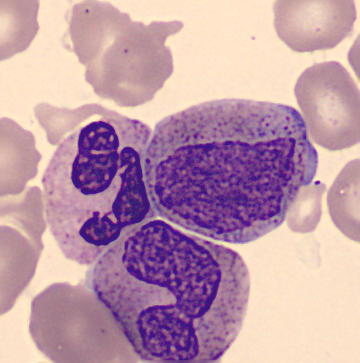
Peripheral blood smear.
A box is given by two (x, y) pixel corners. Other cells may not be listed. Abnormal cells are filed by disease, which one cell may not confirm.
Myelocyte: (144, 96)-(317, 246)